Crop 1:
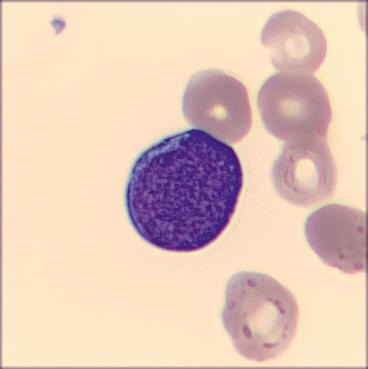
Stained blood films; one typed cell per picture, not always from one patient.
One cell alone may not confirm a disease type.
Lymphoblast.
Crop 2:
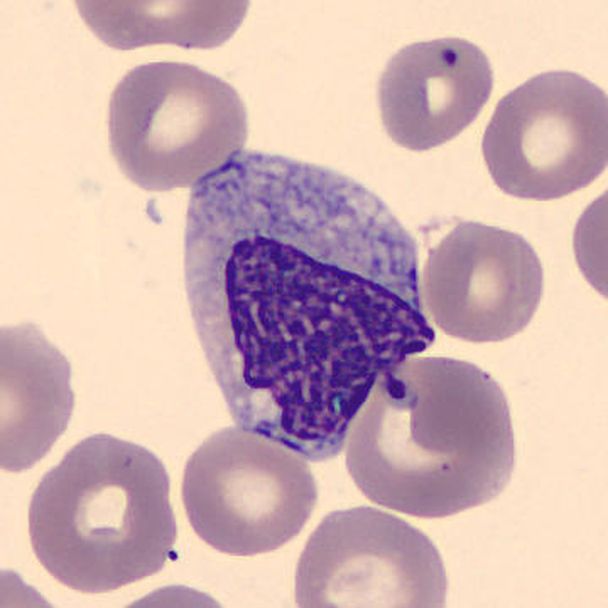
Hyperbasophilic/activated lymphocyte.
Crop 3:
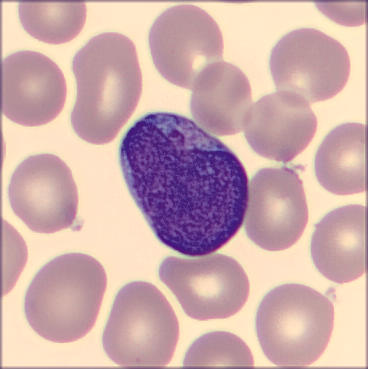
Myeloblast.